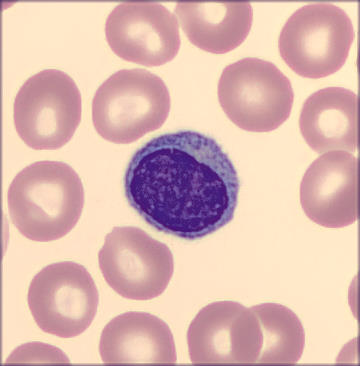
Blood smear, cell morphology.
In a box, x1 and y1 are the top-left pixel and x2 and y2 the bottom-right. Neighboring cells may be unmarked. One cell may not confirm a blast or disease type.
Lymphocyte: x1=123 y1=127 x2=240 y2=239